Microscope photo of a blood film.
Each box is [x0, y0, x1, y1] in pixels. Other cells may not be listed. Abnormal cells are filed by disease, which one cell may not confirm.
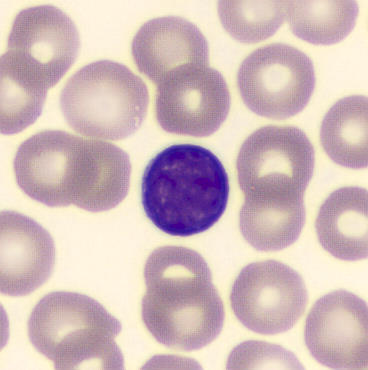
[137, 139, 232, 239]: marginal zone lymphoma cell